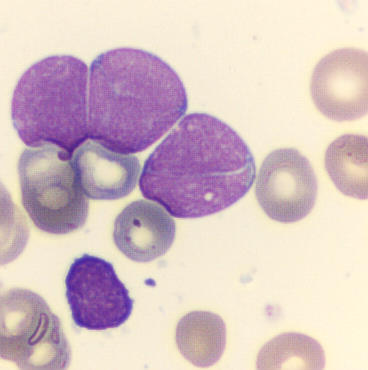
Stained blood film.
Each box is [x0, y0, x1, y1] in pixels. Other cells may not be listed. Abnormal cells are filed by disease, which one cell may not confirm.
Lymphoblast: [140, 111, 258, 221]